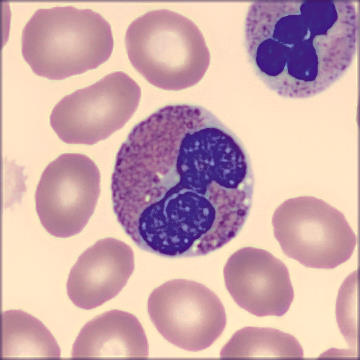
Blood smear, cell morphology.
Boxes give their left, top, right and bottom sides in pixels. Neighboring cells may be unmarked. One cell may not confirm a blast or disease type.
Eosinophil: left=109, top=103, right=256, bottom=261